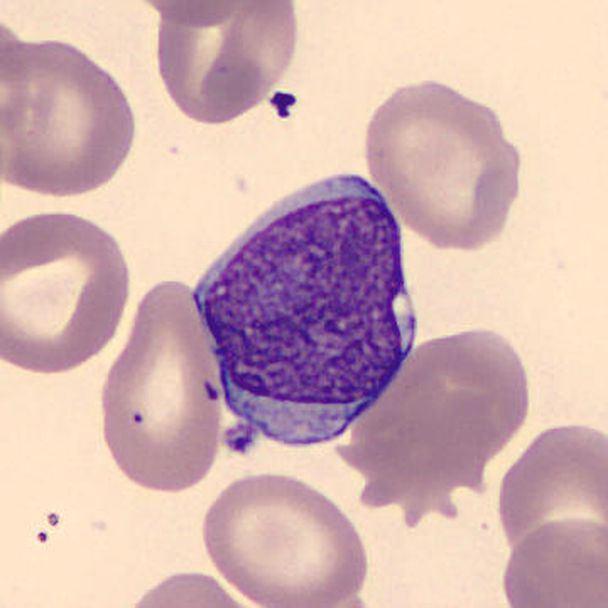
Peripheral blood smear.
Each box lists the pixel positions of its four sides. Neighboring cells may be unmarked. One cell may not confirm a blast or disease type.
Myeloblast: left=191, top=174, right=421, bottom=444